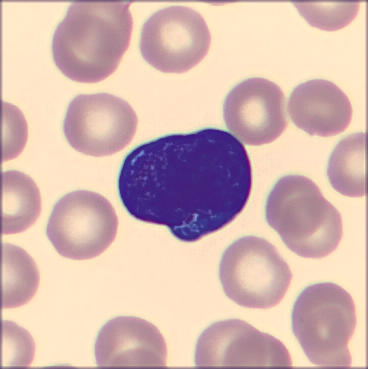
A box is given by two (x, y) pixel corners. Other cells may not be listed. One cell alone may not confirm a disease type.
Peripheral blood smear.
(116, 124)-(254, 243): lymphoblast